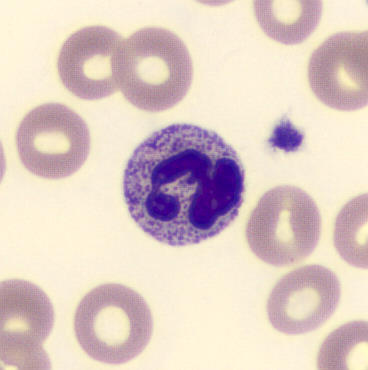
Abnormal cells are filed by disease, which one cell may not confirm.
Peripheral blood smear.
Classified as a neutrophil.